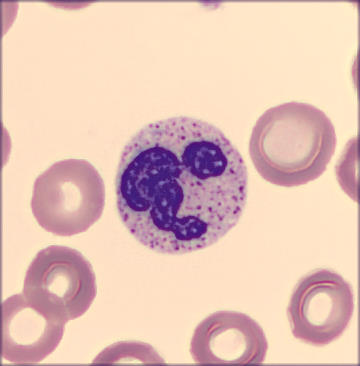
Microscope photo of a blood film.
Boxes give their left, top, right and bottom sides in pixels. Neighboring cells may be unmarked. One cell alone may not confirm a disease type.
Neutrophil: left=112, top=115, right=249, bottom=257